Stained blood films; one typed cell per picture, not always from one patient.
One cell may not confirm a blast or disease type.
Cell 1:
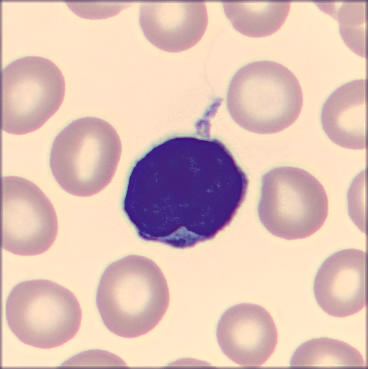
Sézary cell.
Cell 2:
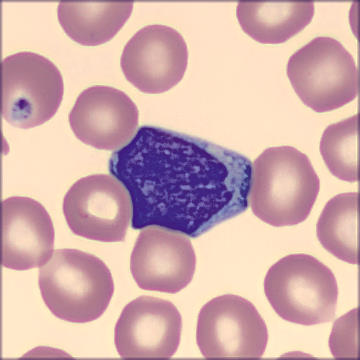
Chronic lymphocytic leukemia cell.
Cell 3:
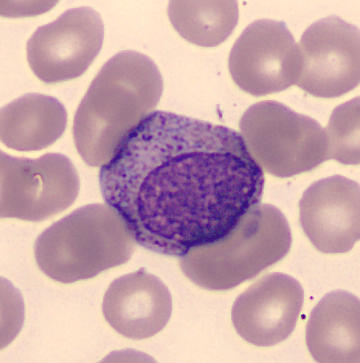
Large granular lymphocyte.
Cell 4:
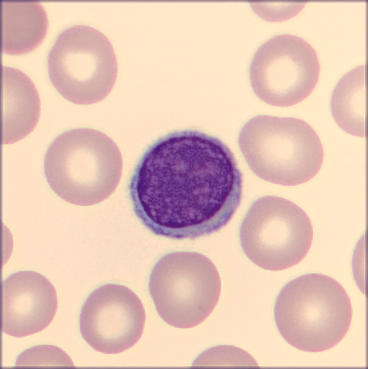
Marginal zone lymphoma cell.